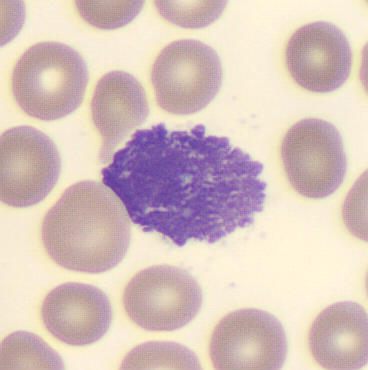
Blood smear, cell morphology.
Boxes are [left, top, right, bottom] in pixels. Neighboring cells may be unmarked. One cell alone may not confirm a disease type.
[100, 118, 268, 248]: lysed cell